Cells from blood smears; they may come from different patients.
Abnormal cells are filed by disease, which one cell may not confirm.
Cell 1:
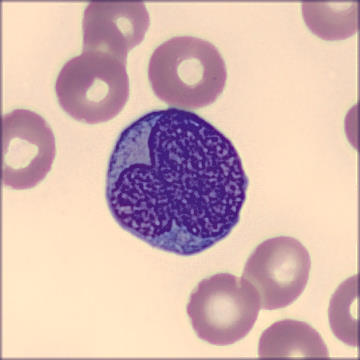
Undifferentiated blast.
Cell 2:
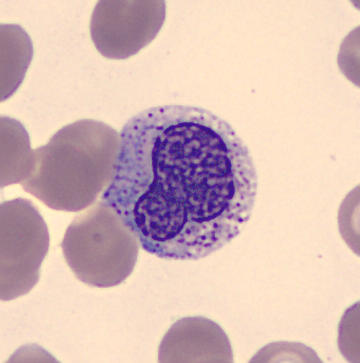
Metamyelocyte.
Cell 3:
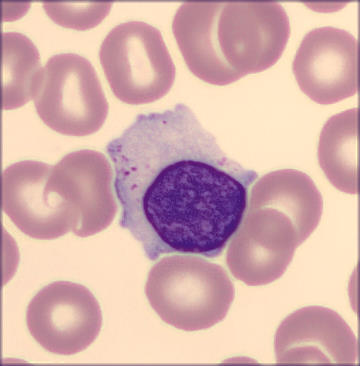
Large granular lymphocyte.
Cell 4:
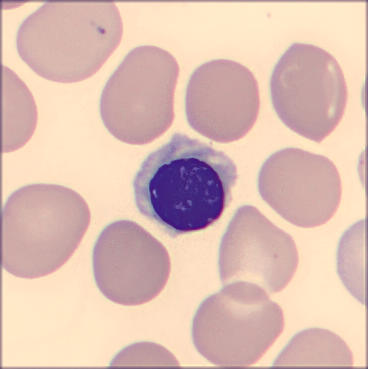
Erythroblast.
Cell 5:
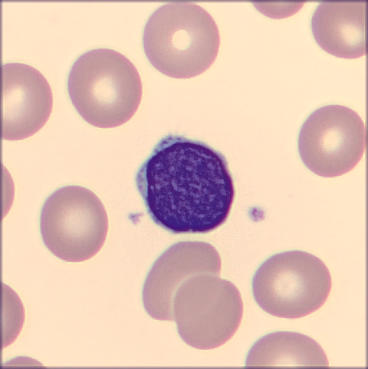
Follicular lymphoma cell.
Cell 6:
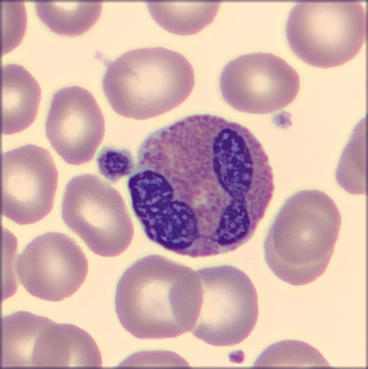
Eosinophil.